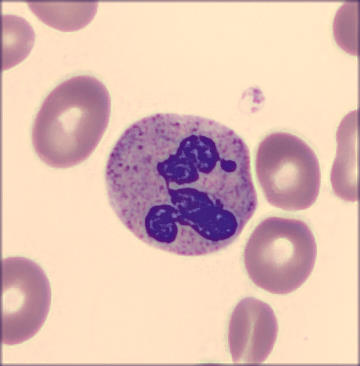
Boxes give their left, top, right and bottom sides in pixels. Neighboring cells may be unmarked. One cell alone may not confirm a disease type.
Peripheral blood smear.
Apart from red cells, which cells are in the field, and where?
Neutrophil: left=102, top=111, right=257, bottom=259